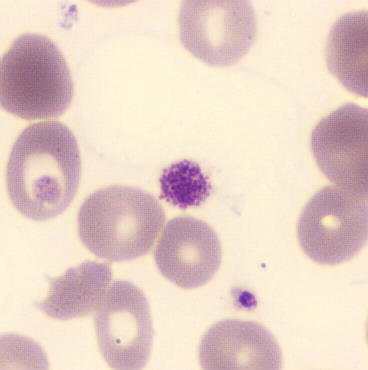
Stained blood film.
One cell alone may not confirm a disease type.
The cell is a giant platelet.